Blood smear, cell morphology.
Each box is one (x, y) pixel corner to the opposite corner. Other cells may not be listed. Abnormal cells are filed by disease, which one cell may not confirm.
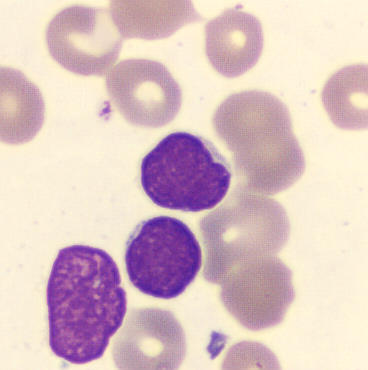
(122, 212) to (202, 298): follicular lymphoma cell
(136, 129) to (231, 212): follicular lymphoma cell